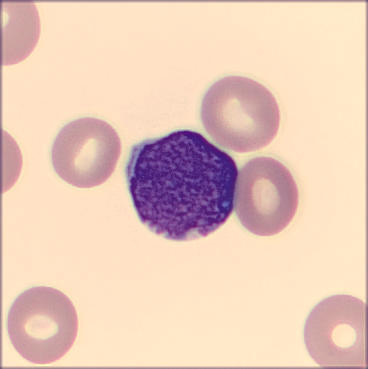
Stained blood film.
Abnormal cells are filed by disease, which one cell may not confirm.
This is a lymphoblast.